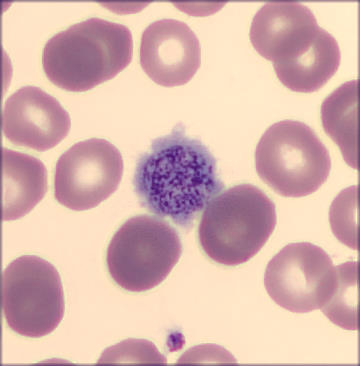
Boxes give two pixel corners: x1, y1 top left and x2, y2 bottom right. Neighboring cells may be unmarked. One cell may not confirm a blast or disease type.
Stained blood film.
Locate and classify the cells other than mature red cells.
Giant platelet: x1=131 y1=129 x2=221 y2=226